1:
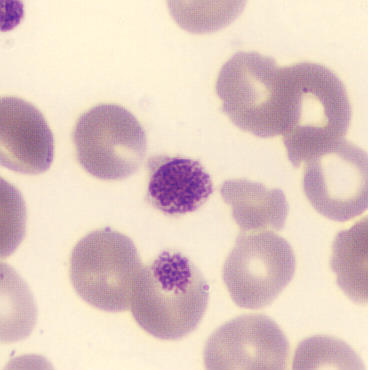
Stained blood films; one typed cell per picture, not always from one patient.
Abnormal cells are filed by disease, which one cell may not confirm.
Giant platelet.
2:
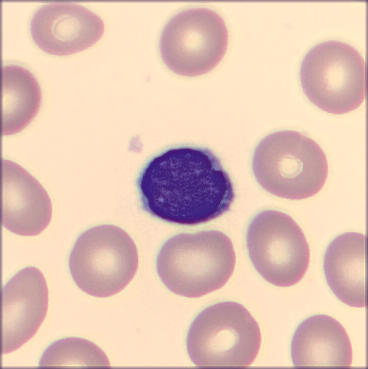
Lymphocyte.
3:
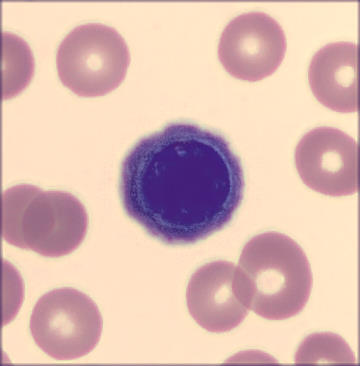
Erythroblast.
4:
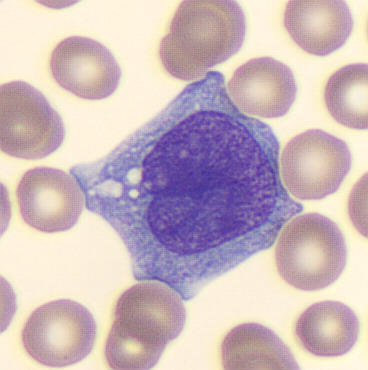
Monoblast.